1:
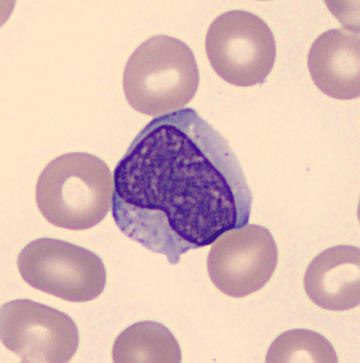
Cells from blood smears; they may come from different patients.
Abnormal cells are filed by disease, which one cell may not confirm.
Hyperbasophilic/activated lymphocyte.
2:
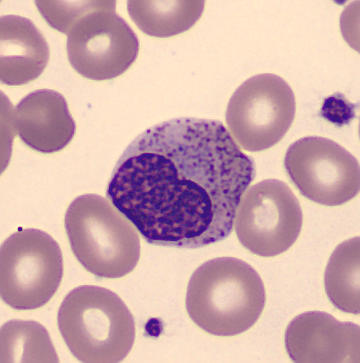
Metamyelocyte.
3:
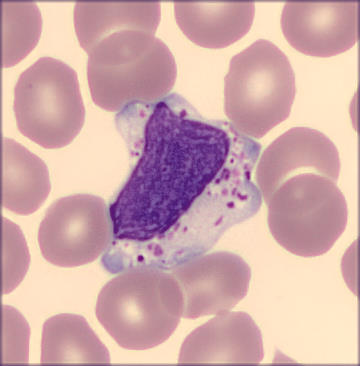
Large granular lymphocyte.